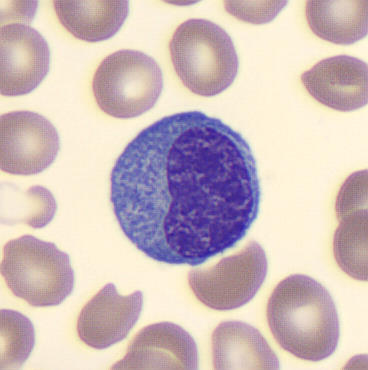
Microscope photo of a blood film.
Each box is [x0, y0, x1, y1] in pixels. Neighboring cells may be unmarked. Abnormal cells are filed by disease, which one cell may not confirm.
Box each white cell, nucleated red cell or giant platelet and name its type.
Hyperbasophilic/activated lymphocyte: [106, 108, 266, 268]